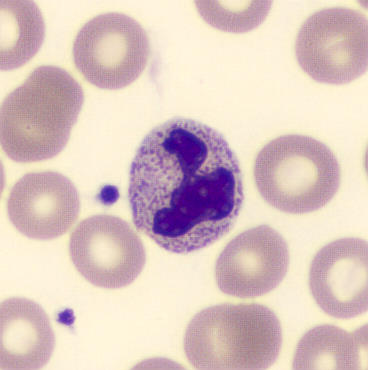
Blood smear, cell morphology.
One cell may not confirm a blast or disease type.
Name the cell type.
This is a neutrophil.